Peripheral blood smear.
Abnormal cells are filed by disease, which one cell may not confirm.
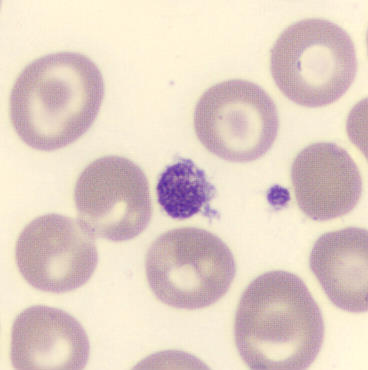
Classified as a giant platelet.